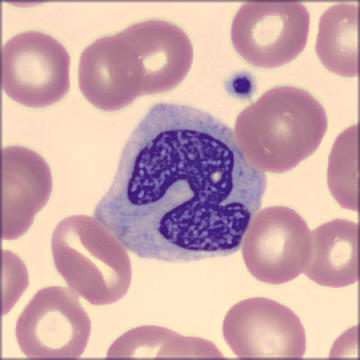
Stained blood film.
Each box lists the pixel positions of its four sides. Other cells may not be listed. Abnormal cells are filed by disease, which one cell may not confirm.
left=94, top=102, right=265, bottom=264: monocyte